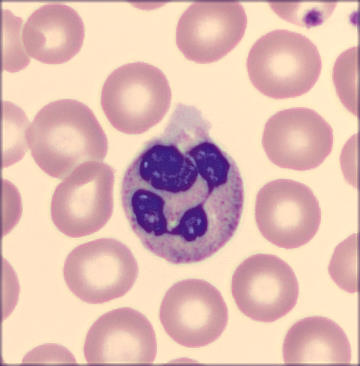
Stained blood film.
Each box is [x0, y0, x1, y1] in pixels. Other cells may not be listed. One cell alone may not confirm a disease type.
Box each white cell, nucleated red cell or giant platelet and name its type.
Neutrophil: [120, 106, 246, 265]